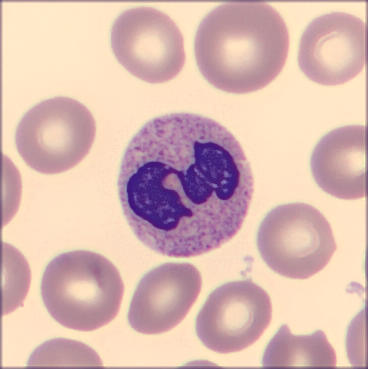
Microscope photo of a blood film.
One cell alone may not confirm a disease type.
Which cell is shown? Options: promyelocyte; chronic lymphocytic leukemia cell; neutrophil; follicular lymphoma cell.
Neutrophil.